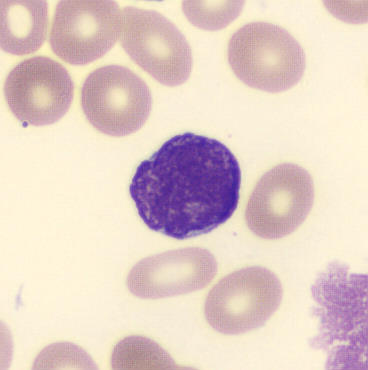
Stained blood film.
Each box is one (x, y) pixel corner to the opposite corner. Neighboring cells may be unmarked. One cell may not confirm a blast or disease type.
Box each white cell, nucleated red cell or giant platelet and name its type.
Mantle cell lymphoma cell: (128, 128) to (243, 241)